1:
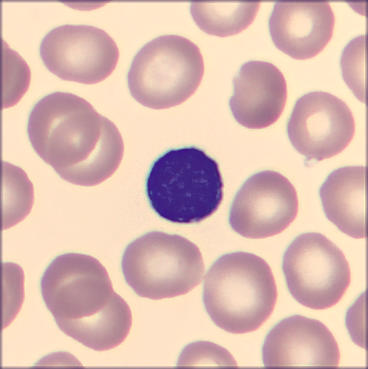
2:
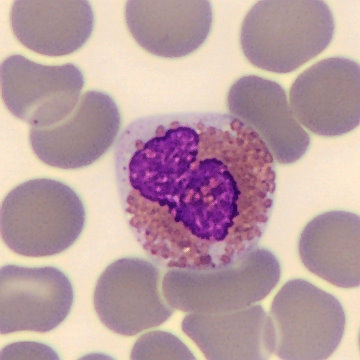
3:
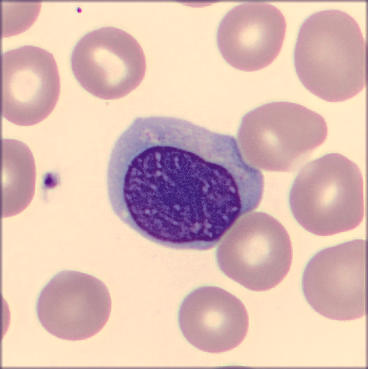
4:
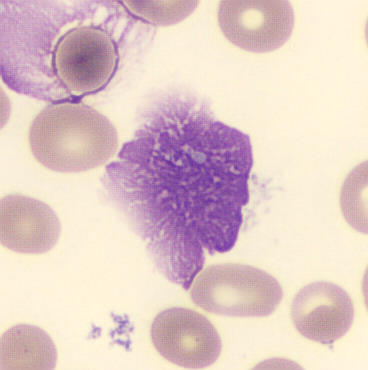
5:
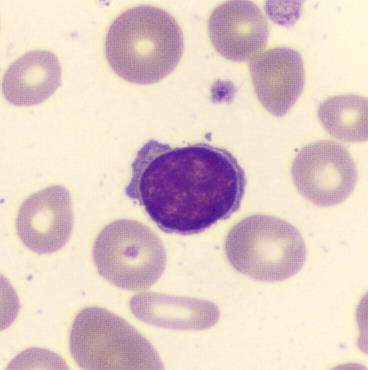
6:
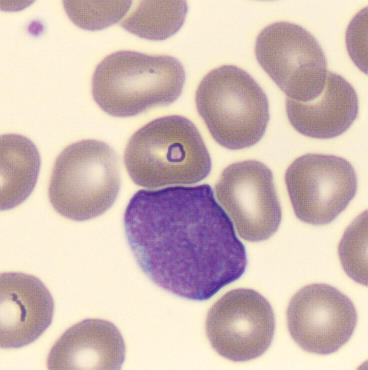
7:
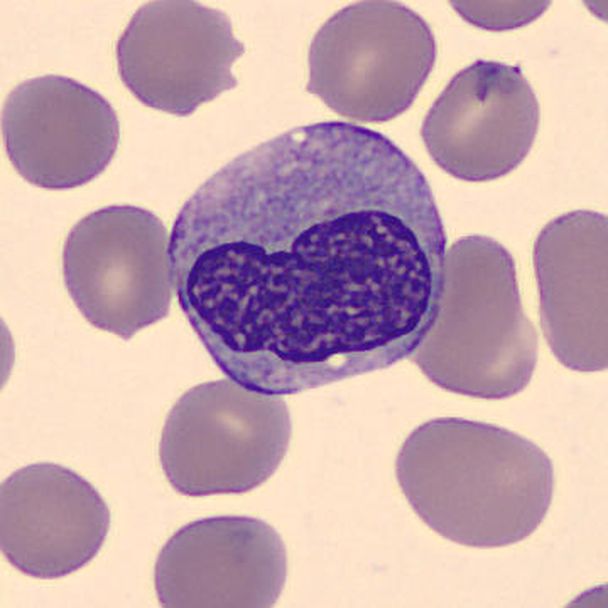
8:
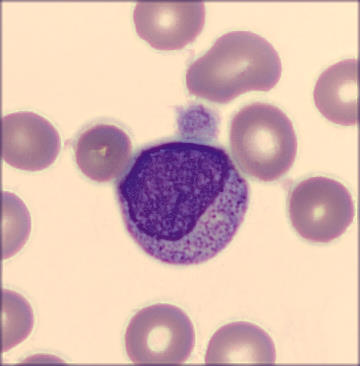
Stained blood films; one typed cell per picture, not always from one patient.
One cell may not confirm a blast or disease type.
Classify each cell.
1: lymphocyte
2: eosinophil
3: hyperbasophilic/activated lymphocyte
4: lysed cell
5: lymphocyte
6: undifferentiated blast
7: monocyte
8: myelocyte